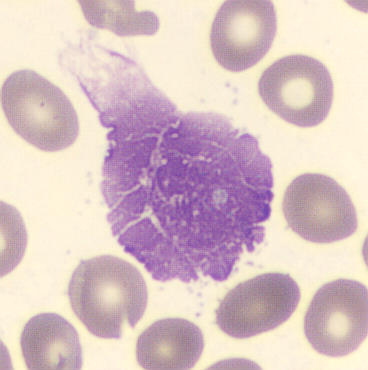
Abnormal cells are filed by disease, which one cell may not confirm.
Peripheral blood smear.
Lysed cell.